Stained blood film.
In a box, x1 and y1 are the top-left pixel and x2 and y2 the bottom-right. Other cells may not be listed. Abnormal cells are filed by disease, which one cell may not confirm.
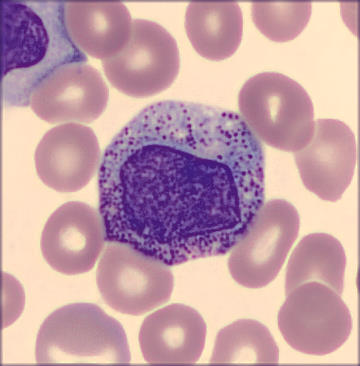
Promyelocyte: x1=95 y1=97 x2=267 y2=267